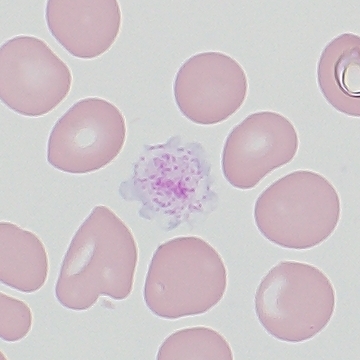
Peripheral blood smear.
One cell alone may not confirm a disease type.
Classified as a giant platelet.